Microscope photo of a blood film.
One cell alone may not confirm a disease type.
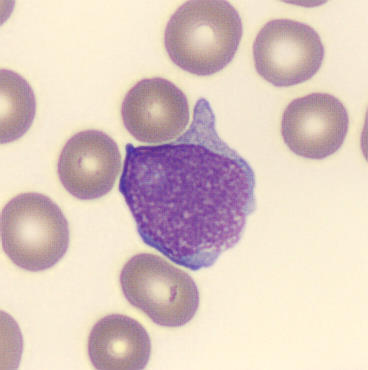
Undifferentiated blast.